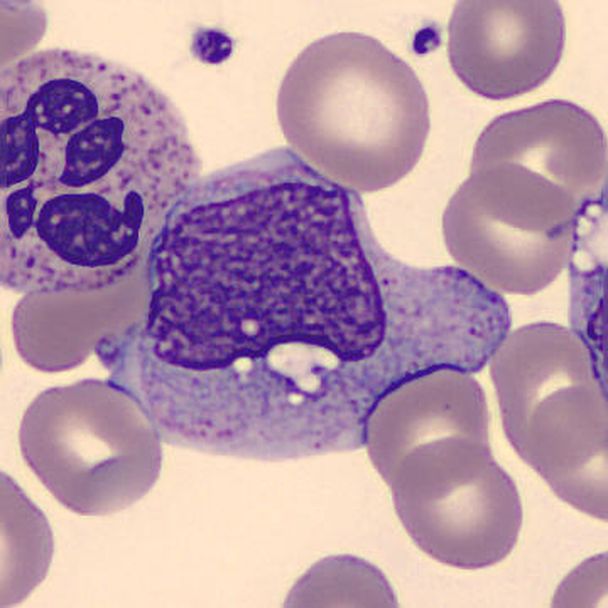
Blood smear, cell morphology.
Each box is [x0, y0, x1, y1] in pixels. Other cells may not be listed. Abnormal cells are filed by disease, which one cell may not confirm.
Monocyte: [124, 145, 402, 465]